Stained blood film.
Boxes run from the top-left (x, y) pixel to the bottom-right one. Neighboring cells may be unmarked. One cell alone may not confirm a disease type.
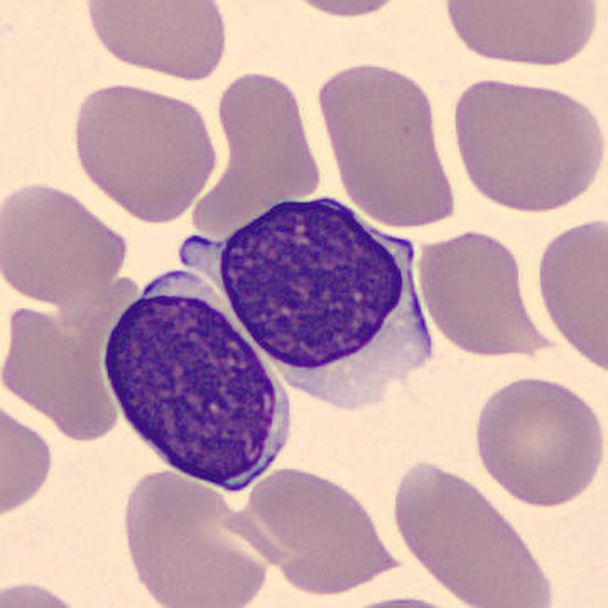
(103, 264) to (290, 491): marginal zone lymphoma cell
(218, 194) to (432, 410): marginal zone lymphoma cell